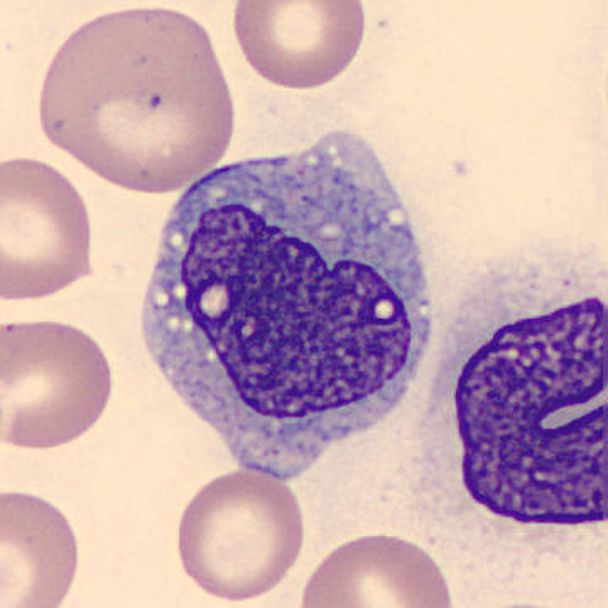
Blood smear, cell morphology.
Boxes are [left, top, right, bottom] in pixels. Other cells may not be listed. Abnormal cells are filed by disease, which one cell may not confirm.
Monocyte: [142, 131, 432, 480]